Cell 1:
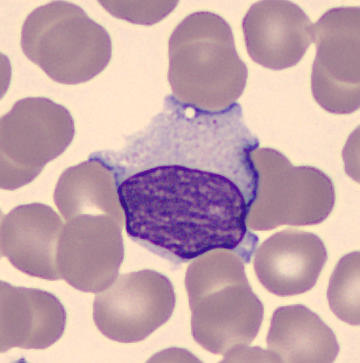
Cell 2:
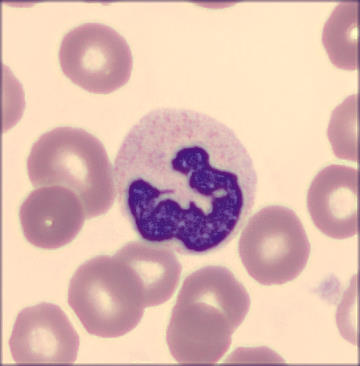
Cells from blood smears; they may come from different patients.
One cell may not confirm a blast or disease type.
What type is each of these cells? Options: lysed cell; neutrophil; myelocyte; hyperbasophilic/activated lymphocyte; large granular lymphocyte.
Cell 1: hyperbasophilic/activated lymphocyte
Cell 2: neutrophil